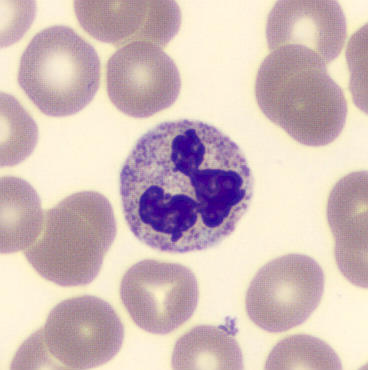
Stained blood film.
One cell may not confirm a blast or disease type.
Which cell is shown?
Neutrophil.